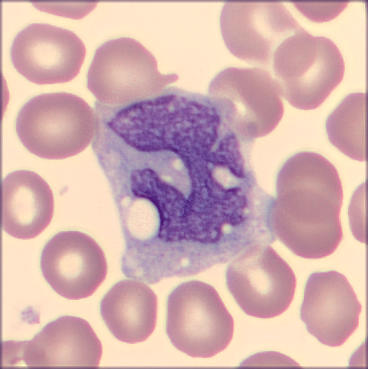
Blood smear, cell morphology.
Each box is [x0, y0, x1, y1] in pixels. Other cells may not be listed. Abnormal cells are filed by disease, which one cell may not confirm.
Monocyte: [91, 86, 262, 287]